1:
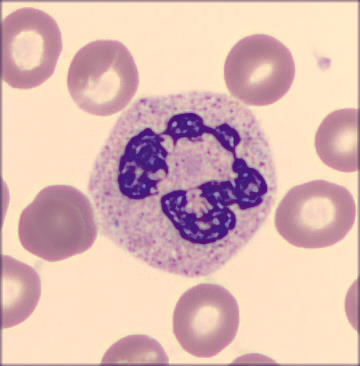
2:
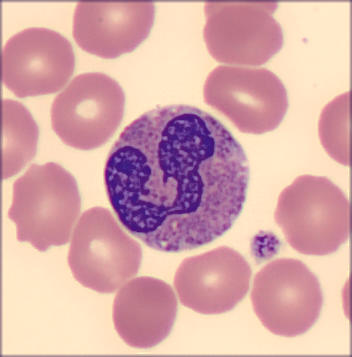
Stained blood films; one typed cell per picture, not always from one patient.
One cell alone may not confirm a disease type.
1: neutrophil
2: eosinophil